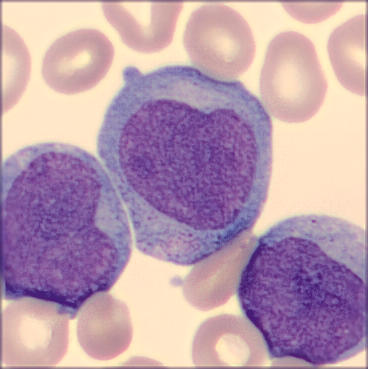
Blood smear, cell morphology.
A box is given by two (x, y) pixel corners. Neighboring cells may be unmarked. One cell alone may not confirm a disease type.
3 cells are marked: monoblast (3).
Monoblast: (1, 139)-(130, 318)
Monoblast: (95, 61)-(271, 265)
Monoblast: (236, 213)-(365, 365)